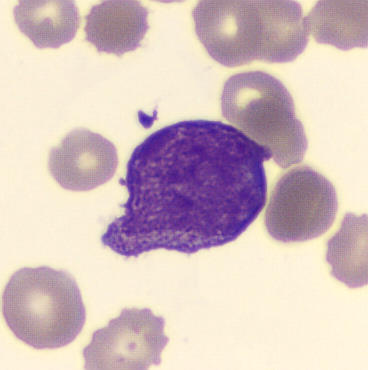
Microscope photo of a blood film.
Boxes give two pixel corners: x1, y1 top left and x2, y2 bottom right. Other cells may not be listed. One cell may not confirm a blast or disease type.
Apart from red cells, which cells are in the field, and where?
Acute promyelocytic leukemia (AML-M3) cell: x1=101 y1=118 x2=270 y2=258